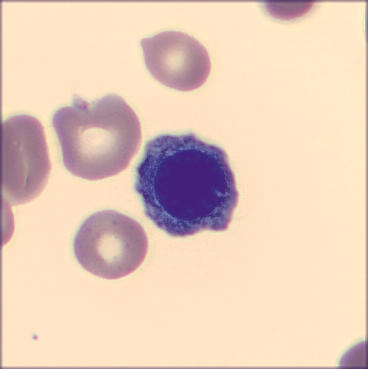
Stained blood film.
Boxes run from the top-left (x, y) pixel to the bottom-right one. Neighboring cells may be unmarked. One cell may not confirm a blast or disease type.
(134, 129) to (238, 238): erythroblast